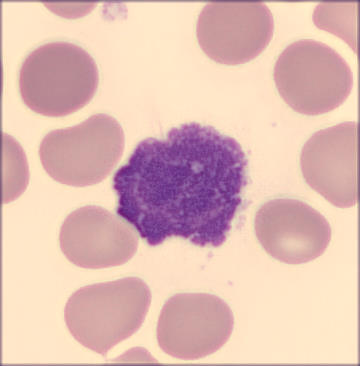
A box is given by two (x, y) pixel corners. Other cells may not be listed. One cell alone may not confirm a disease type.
Blood smear, cell morphology.
Lysed cell: (113, 120)-(250, 249)